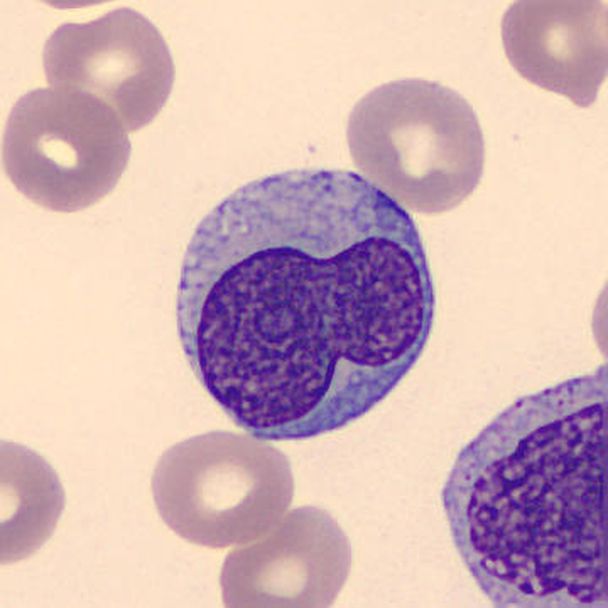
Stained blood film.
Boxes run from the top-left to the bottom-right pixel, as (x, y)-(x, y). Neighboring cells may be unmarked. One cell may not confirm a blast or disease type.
(174, 166)-(442, 445): monoblast